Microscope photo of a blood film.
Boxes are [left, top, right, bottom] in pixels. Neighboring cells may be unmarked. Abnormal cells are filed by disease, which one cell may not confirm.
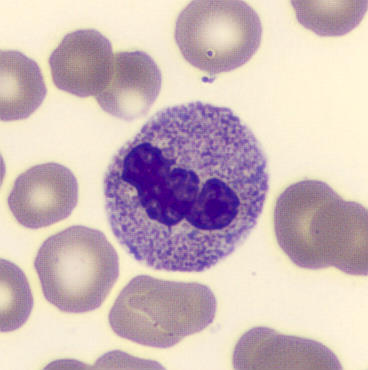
[98, 99, 273, 277]: neutrophil